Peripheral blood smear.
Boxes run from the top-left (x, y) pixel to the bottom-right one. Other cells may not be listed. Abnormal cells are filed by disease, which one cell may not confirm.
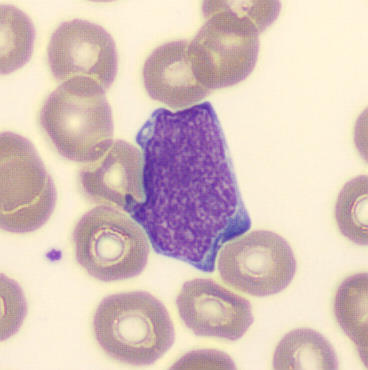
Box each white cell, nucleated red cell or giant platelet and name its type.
Undifferentiated blast: (128, 95) to (253, 277)